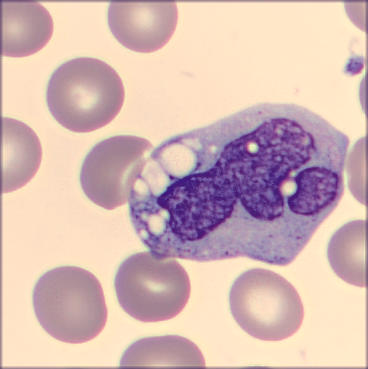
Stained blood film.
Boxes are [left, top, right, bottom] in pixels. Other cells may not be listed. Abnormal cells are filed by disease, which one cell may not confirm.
Monocyte: [127, 100, 344, 267]